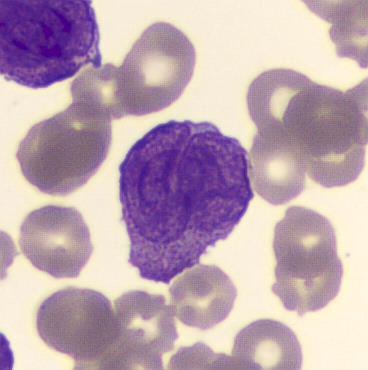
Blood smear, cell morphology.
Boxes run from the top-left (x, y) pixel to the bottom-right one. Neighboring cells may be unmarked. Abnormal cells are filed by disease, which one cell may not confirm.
Acute promyelocytic leukemia (AML-M3) cell: (115, 117) to (254, 285)